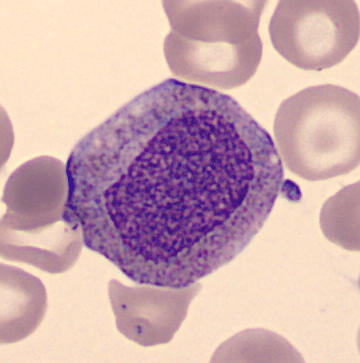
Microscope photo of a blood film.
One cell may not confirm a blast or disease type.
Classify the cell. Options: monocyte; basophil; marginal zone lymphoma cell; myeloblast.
This is a monocyte.